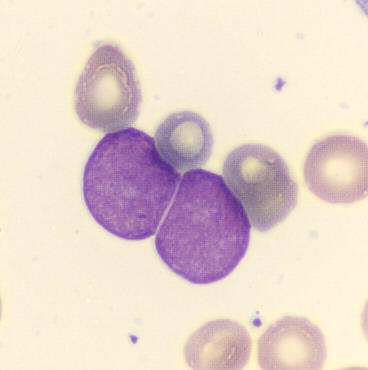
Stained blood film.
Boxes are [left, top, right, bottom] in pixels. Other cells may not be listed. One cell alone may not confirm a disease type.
Lymphoblast: [80, 124, 178, 242]
Lymphoblast: [155, 167, 252, 287]